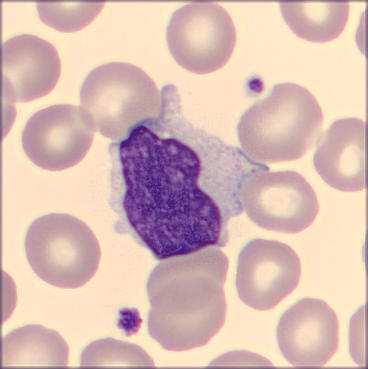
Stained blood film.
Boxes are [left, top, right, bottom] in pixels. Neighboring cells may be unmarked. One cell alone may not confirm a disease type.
Large granular lymphocyte: [107, 108, 244, 260]